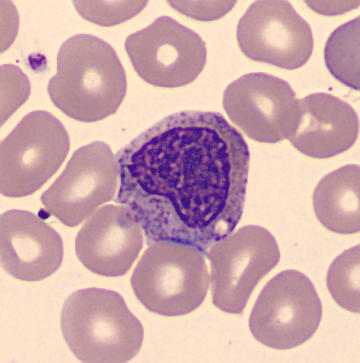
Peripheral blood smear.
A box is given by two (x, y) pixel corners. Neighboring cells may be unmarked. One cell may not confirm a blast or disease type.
Metamyelocyte: (116, 106)-(251, 250)